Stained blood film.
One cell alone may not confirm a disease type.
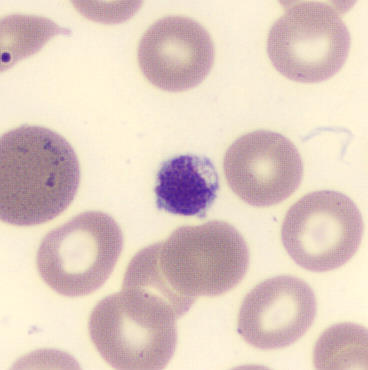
Cell type: giant platelet.